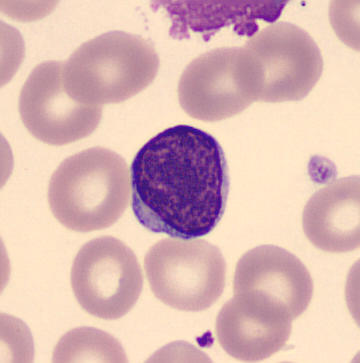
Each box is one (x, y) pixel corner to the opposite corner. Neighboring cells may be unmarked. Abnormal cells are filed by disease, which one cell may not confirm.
Stained blood film.
(130, 123) to (229, 240): chronic lymphocytic leukemia cell